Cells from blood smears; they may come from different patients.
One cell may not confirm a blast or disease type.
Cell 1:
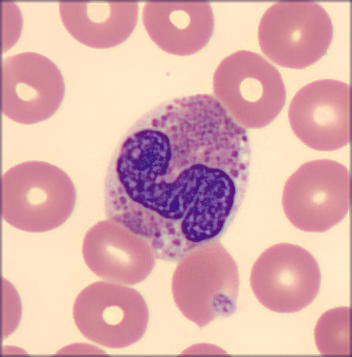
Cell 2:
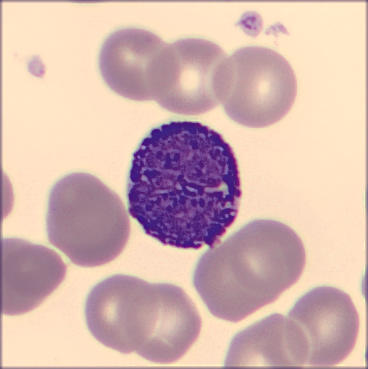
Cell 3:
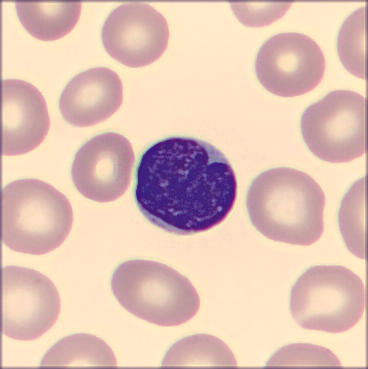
Cell 1: eosinophil
Cell 2: basophil
Cell 3: chronic lymphocytic leukemia cell